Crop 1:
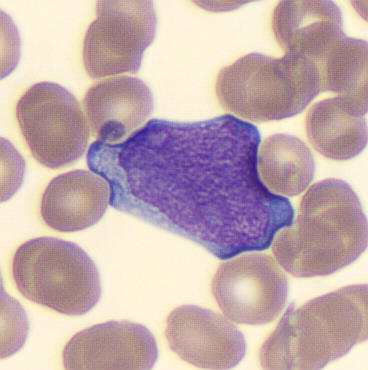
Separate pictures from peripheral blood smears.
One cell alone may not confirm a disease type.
Myeloblast.
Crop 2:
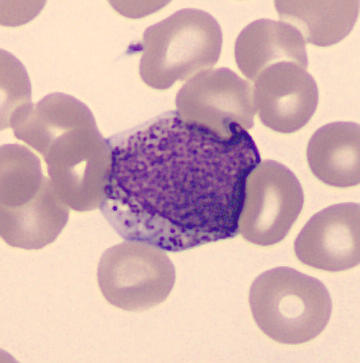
Large granular lymphocyte.
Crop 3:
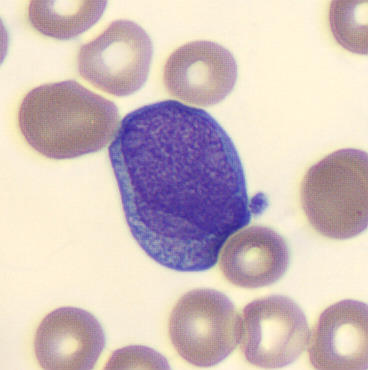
Myeloblast.